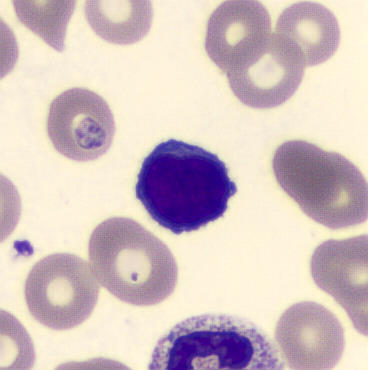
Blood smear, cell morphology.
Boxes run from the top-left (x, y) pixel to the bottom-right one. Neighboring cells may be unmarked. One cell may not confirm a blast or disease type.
Lymphocyte: (133, 134) to (239, 235)